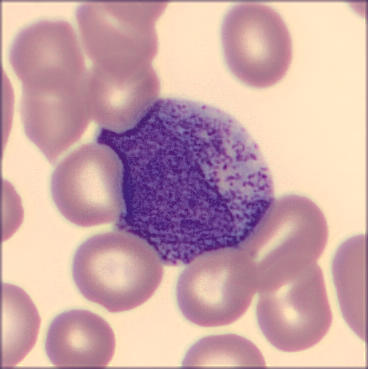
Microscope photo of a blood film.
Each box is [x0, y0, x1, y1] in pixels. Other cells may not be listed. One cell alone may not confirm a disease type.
Promyelocyte: [98, 97, 275, 265]